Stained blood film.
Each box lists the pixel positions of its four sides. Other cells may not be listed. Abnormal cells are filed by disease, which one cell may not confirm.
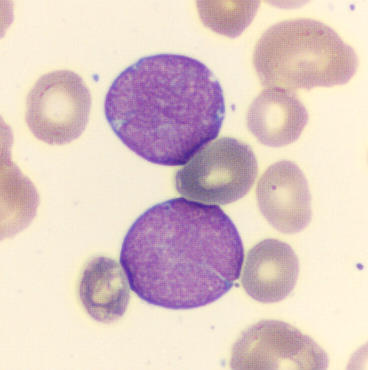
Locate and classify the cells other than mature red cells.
Lymphoblast: left=103, top=50, right=226, bottom=168
Lymphoblast: left=119, top=195, right=244, bottom=311